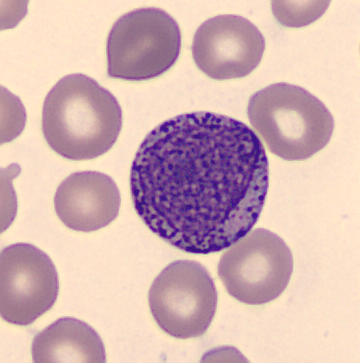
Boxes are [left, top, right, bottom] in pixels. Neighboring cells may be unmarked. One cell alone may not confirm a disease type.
Microscope photo of a blood film.
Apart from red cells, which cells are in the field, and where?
Myelocyte: [130, 110, 271, 257]